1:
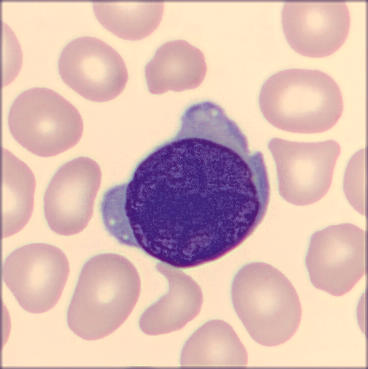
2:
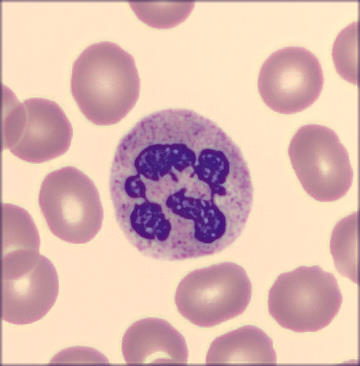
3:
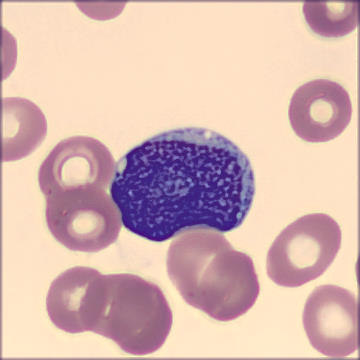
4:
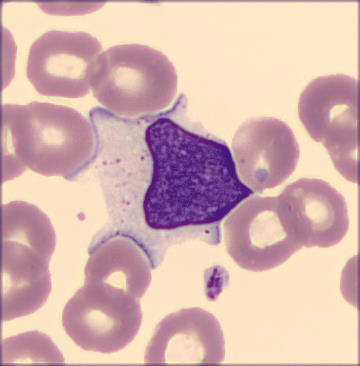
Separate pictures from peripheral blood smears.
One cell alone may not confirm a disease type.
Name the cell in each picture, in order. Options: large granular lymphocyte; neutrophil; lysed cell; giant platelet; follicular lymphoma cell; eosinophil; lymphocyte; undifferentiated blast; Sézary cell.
1: Sézary cell
2: neutrophil
3: undifferentiated blast
4: large granular lymphocyte